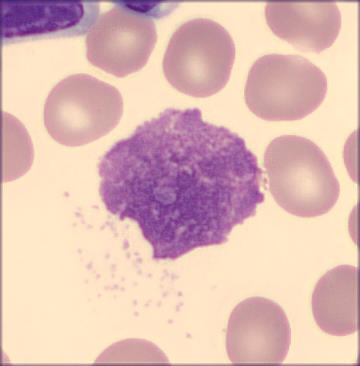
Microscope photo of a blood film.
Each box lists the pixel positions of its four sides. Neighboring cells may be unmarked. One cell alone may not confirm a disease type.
Lysed cell: left=98, top=104, right=263, bottom=258